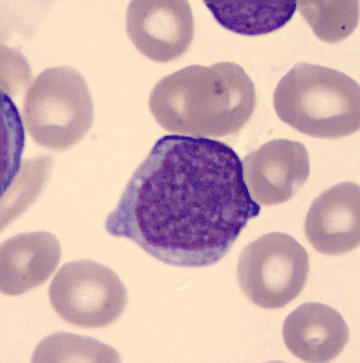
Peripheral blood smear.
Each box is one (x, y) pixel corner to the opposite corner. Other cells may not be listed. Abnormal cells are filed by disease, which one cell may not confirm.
(104, 131) to (259, 271): lymphoblast